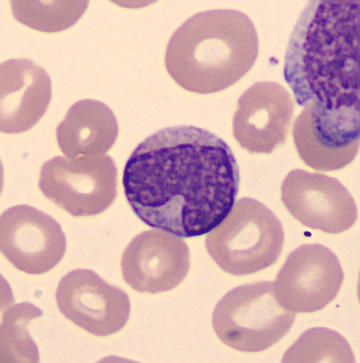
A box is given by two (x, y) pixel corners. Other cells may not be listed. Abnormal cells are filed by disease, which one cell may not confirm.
Microscope photo of a blood film.
(120, 123)-(241, 238): metamyelocyte